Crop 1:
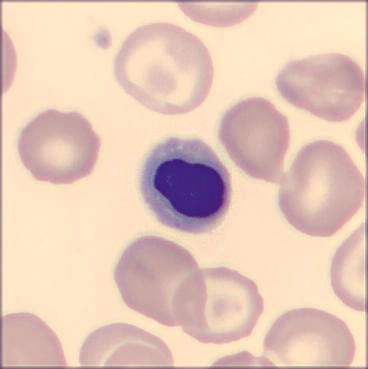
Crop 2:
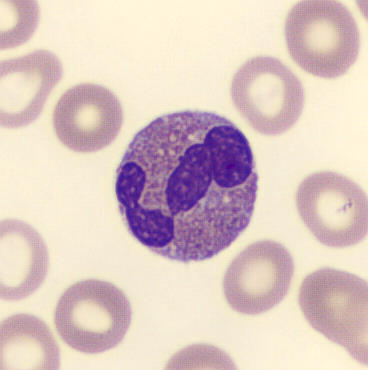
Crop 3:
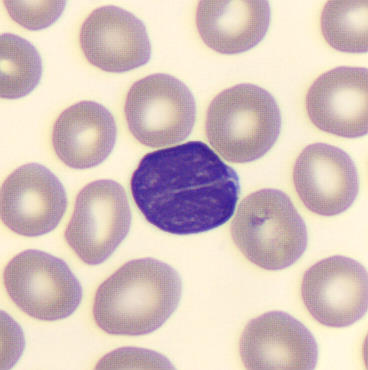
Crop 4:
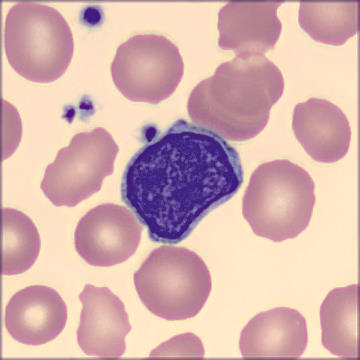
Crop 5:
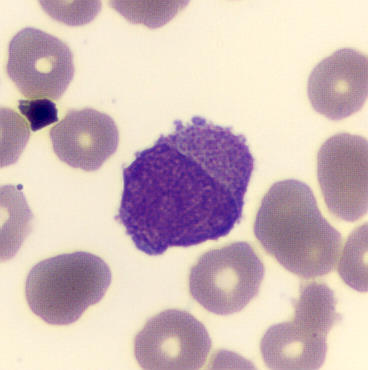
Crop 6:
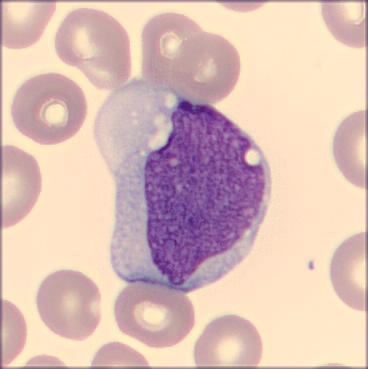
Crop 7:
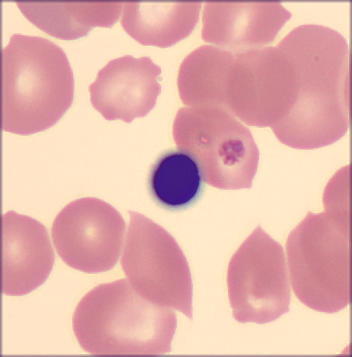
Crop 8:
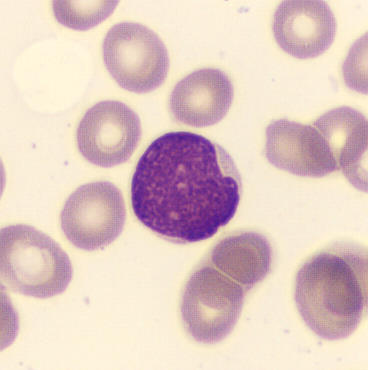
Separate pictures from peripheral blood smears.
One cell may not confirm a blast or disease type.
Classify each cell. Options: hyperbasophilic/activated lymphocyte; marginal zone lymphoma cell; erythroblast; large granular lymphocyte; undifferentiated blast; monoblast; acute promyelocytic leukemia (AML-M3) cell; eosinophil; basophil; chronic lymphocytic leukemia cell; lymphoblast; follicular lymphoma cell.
Crop 1: erythroblast
Crop 2: eosinophil
Crop 3: follicular lymphoma cell
Crop 4: chronic lymphocytic leukemia cell
Crop 5: acute promyelocytic leukemia (AML-M3) cell
Crop 6: monoblast
Crop 7: erythroblast
Crop 8: lymphoblast